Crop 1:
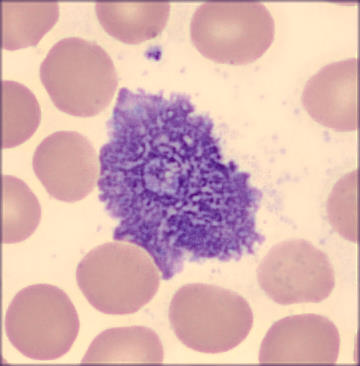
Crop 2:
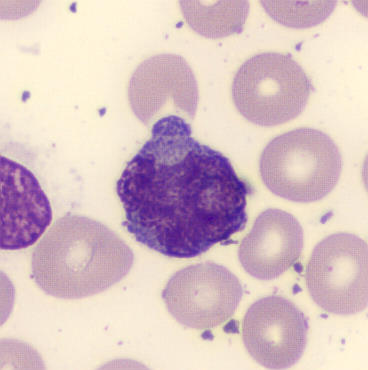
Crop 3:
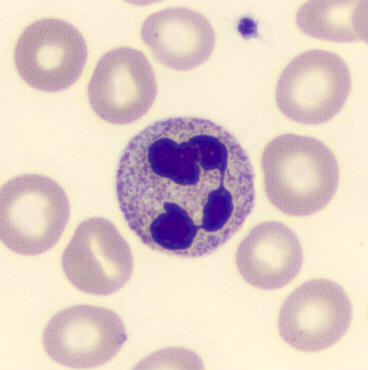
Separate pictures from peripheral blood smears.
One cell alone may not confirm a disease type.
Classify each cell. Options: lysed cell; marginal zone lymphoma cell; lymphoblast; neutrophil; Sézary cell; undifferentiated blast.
Crop 1: lysed cell
Crop 2: lymphoblast
Crop 3: neutrophil